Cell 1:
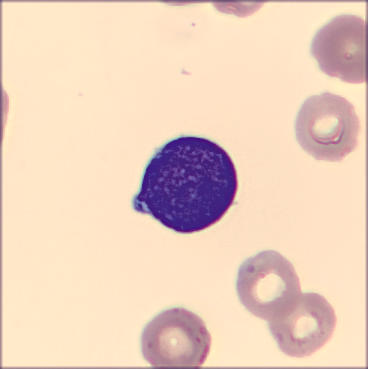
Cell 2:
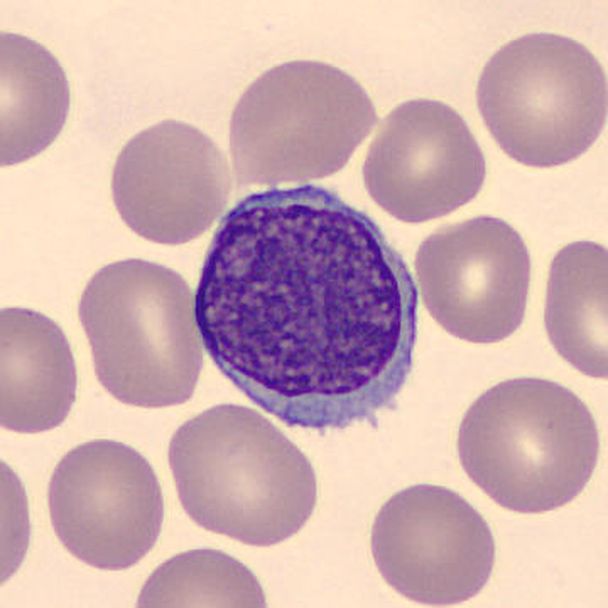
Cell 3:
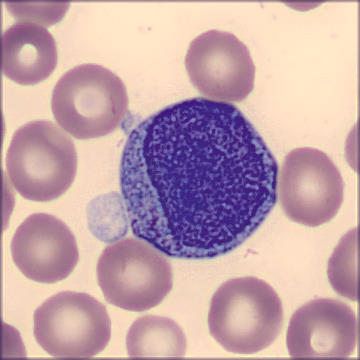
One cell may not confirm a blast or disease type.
Cells from blood smears; they may come from different patients.
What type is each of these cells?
Cell 1: lymphoblast
Cell 2: marginal zone lymphoma cell
Cell 3: acute promyelocytic leukemia (AML-M3) cell